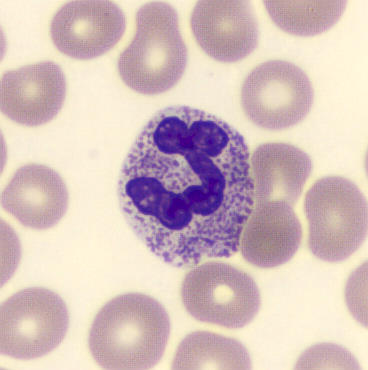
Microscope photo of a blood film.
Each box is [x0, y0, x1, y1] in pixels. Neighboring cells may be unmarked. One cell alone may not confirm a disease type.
Neutrophil: [114, 104, 256, 269]